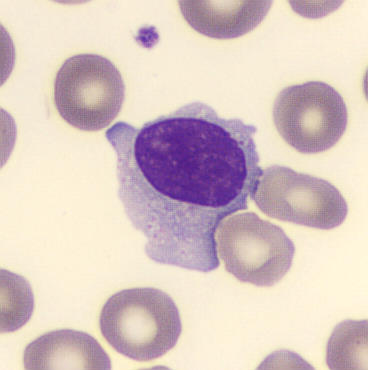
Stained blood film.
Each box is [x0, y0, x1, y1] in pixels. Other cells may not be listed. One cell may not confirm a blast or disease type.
Hyperbasophilic/activated lymphocyte: [113, 100, 262, 274]